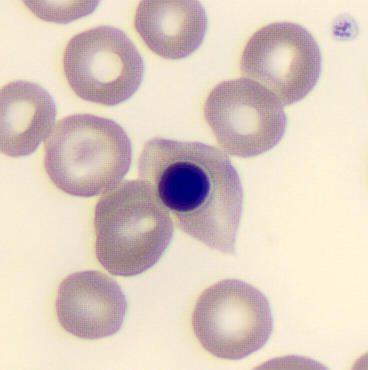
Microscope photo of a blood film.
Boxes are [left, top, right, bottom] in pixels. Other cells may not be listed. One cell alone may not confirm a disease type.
Erythroblast: [139, 133, 246, 255]